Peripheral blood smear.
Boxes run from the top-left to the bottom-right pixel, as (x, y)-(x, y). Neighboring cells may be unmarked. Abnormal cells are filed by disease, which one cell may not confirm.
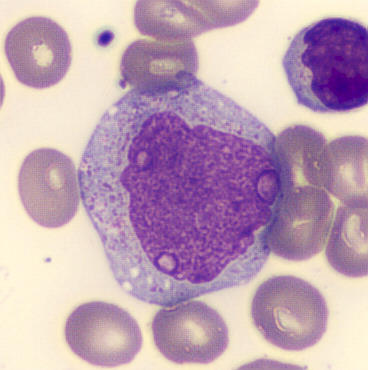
Monoblast: (72, 66)-(292, 310)
Lymphocyte: (279, 12)-(367, 116)